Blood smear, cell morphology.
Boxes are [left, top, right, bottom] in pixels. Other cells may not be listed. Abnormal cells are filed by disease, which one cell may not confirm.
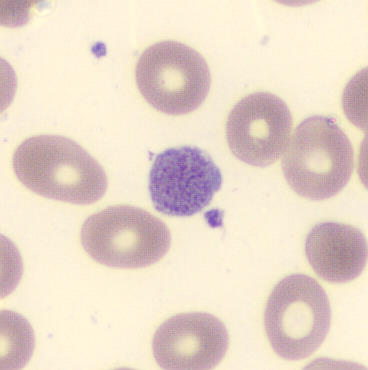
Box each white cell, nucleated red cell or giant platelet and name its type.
Giant platelet: [146, 141, 223, 217]